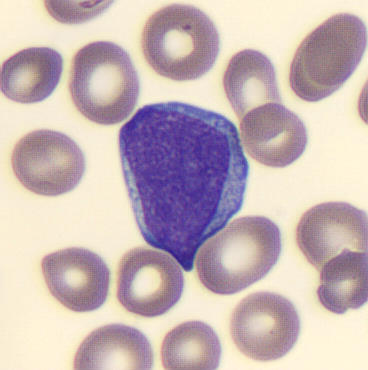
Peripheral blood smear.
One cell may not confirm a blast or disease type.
This is an undifferentiated blast.